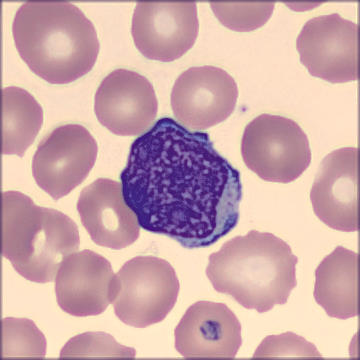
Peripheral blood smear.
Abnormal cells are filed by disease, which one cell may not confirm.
Lymphoblast.